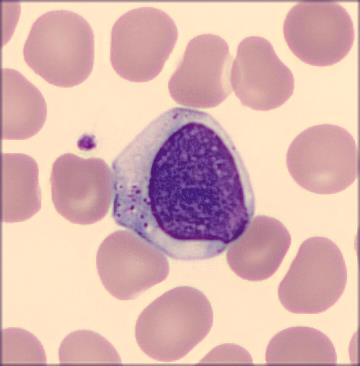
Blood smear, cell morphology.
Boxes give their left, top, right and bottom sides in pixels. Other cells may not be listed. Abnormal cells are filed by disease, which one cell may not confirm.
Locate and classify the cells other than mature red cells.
Large granular lymphocyte: left=111, top=106, right=254, bottom=262